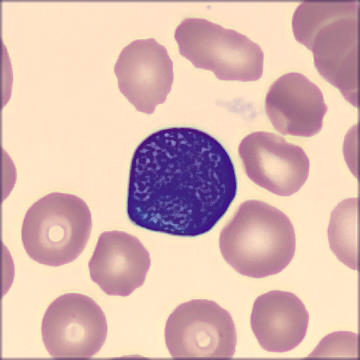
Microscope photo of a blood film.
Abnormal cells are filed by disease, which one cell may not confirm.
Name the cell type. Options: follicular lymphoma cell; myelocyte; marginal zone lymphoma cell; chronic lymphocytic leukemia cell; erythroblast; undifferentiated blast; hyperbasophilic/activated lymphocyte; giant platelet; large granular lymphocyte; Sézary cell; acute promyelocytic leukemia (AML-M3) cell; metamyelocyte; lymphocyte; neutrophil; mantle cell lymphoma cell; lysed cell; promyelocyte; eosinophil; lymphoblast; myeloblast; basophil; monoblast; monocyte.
Lymphoblast.